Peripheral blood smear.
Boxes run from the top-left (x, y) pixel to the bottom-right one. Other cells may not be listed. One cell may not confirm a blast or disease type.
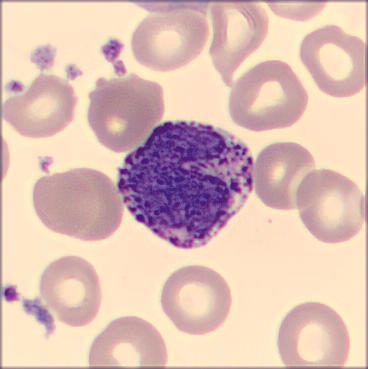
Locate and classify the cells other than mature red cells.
Basophil: (115, 117) to (255, 250)